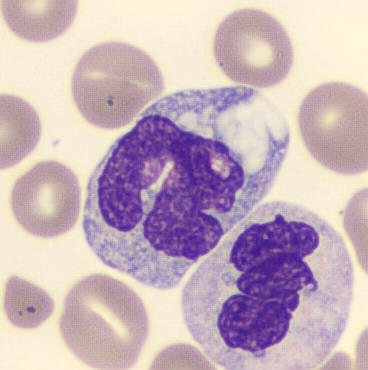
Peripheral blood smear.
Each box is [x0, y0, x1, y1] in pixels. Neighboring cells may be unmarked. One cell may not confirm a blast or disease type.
Monocyte: [81, 84, 288, 293]
Neutrophil: [180, 199, 357, 369]